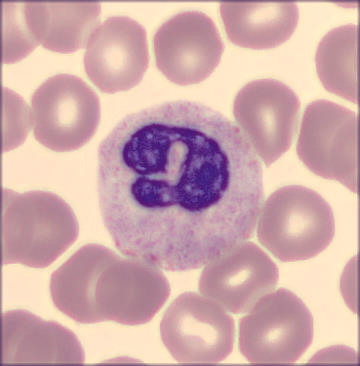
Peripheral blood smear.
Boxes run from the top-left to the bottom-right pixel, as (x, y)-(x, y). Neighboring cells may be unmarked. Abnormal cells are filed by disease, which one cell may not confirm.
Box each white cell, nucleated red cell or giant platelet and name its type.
Neutrophil: (93, 98)-(262, 273)